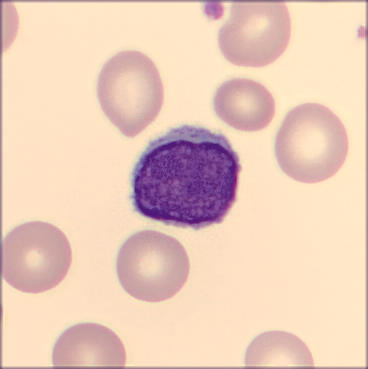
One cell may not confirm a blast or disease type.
Microscope photo of a blood film.
Marginal zone lymphoma cell.